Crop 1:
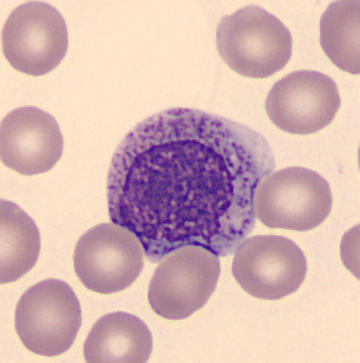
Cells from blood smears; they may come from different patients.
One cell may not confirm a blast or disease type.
Myelocyte.
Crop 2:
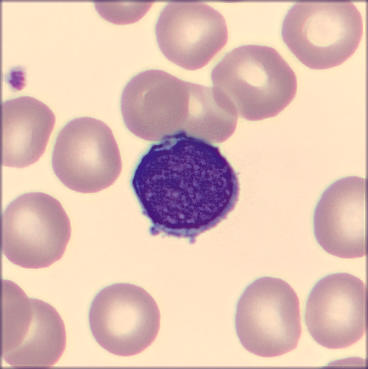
Lymphoblast.